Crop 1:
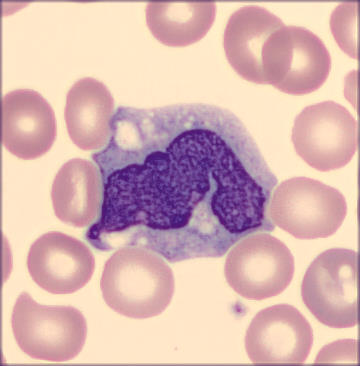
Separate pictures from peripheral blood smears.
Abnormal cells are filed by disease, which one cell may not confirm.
Monocyte.
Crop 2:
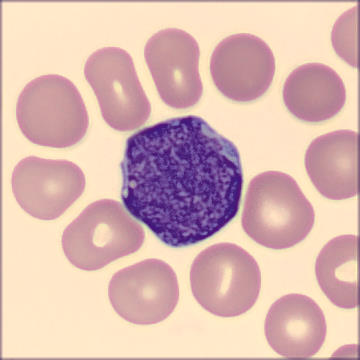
Undifferentiated blast.
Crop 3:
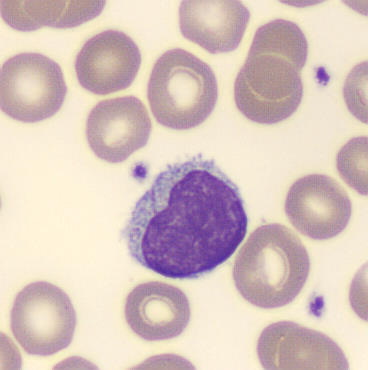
Large granular lymphocyte.